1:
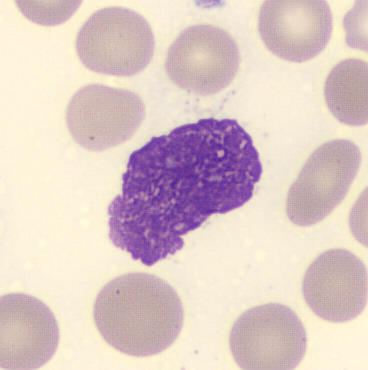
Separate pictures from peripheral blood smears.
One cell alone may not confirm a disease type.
Lysed cell.
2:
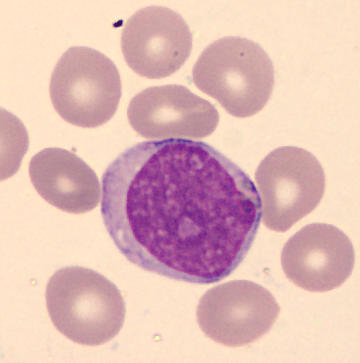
Marginal zone lymphoma cell.
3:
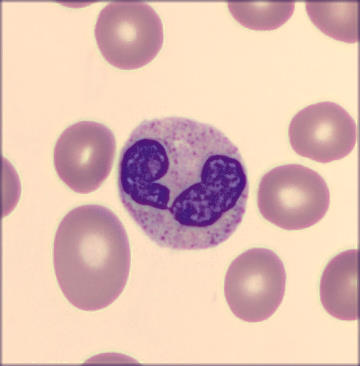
Neutrophil.
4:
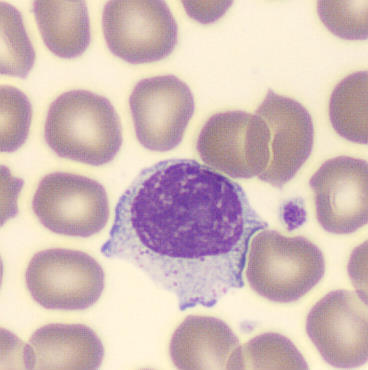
Large granular lymphocyte.
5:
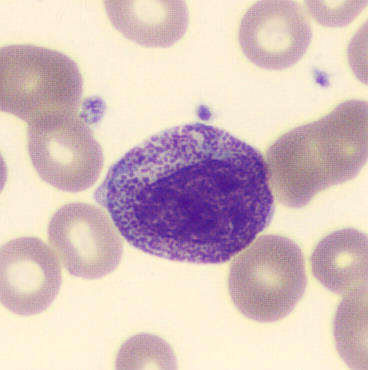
Promyelocyte.
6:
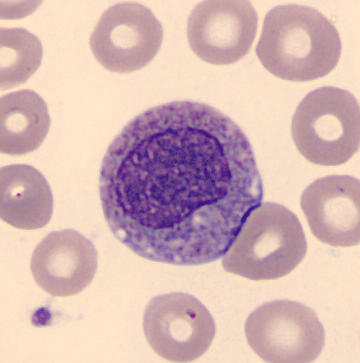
Myelocyte.